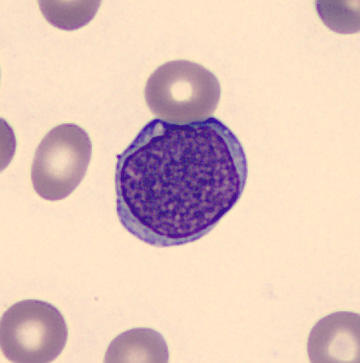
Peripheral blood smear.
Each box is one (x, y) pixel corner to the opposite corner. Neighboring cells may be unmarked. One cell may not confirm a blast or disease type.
(112, 113) to (249, 248): lymphoblast